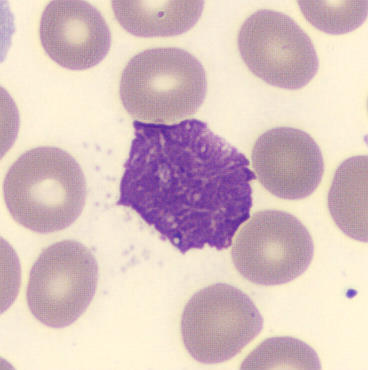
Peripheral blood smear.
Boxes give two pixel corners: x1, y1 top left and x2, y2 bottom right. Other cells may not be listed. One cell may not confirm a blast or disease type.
Lysed cell: x1=117 y1=115 x2=256 y2=255